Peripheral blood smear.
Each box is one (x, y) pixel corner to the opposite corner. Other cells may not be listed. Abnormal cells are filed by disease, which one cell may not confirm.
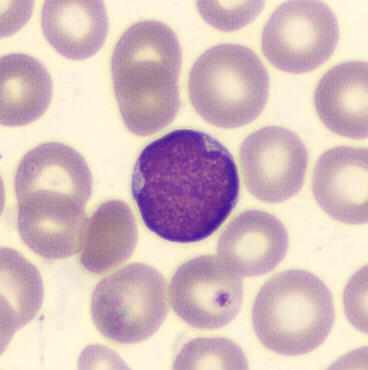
Mantle cell lymphoma cell: (129, 125) to (241, 244)